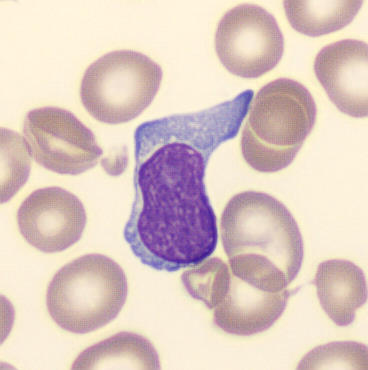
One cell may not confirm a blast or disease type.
Stained blood film.
Cell type: hyperbasophilic/activated lymphocyte.